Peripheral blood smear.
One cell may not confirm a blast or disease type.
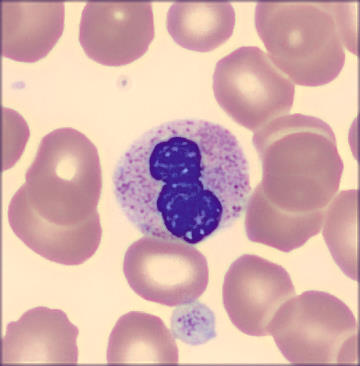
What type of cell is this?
Neutrophil.